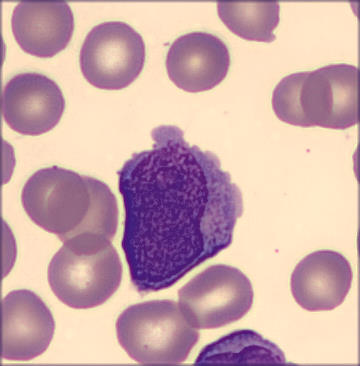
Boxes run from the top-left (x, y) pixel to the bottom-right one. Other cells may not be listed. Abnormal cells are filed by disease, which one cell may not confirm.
Microscope photo of a blood film.
Acute promyelocytic leukemia (AML-M3) cell: (115, 127) to (242, 292)